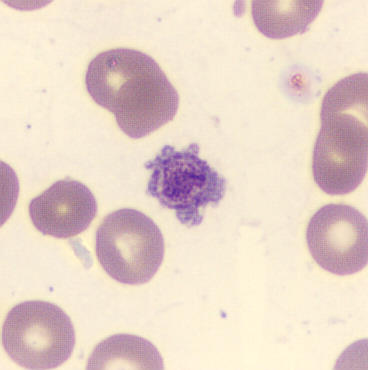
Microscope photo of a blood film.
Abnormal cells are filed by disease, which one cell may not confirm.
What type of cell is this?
Giant platelet.